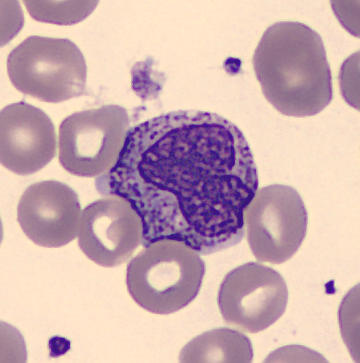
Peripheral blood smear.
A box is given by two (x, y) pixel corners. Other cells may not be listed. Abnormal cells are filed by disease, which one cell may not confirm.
Metamyelocyte: (98, 104)-(259, 256)